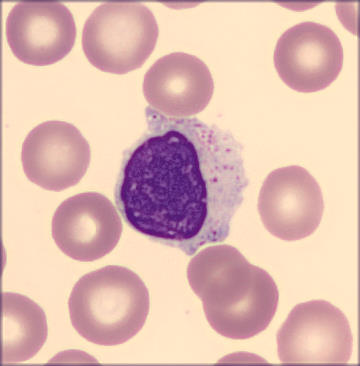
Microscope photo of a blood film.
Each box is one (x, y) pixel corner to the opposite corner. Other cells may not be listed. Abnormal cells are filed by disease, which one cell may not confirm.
Large granular lymphocyte: (115, 114) to (247, 257)